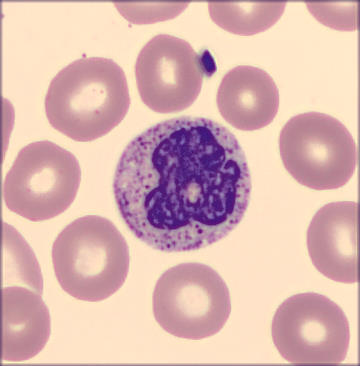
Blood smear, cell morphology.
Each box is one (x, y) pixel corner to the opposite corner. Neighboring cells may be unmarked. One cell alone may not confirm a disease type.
Neutrophil: (111, 114) to (254, 255)